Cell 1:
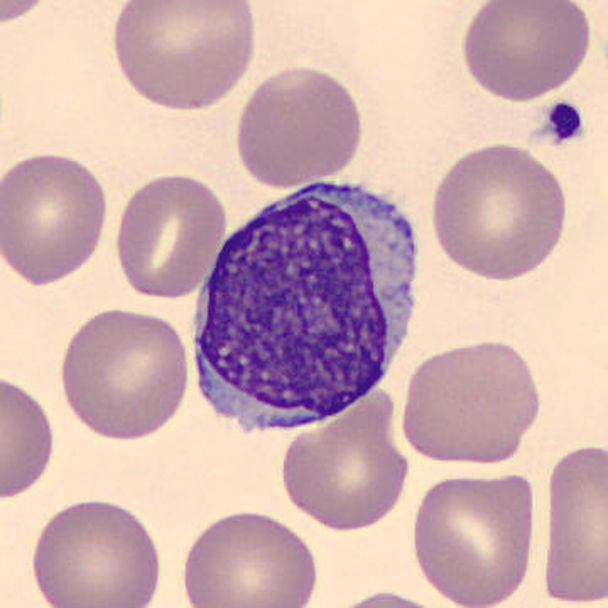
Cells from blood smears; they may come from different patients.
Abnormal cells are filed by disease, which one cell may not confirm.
Marginal zone lymphoma cell.
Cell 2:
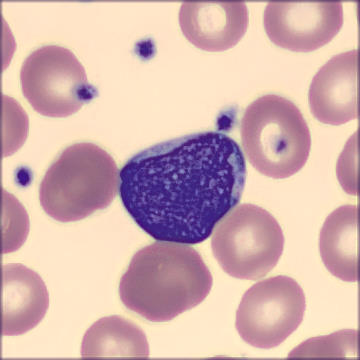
Undifferentiated blast.